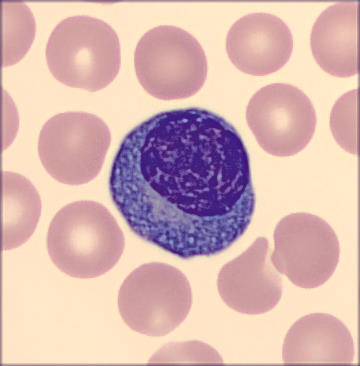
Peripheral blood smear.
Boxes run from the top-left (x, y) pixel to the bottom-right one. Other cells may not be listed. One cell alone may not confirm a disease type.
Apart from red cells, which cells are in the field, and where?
Hyperbasophilic/activated lymphocyte: (107, 104) to (257, 258)